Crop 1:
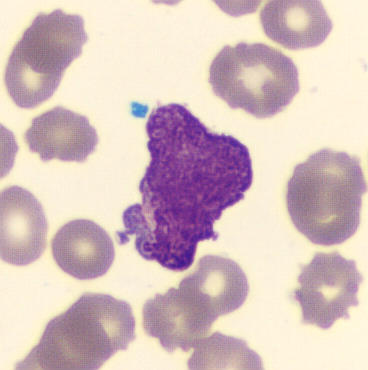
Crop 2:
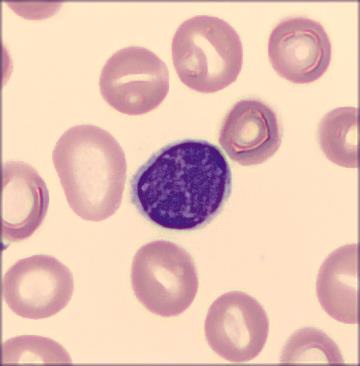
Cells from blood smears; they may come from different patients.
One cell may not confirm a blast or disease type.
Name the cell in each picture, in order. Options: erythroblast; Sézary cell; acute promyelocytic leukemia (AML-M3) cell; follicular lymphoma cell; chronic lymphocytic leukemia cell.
Crop 1: acute promyelocytic leukemia (AML-M3) cell
Crop 2: chronic lymphocytic leukemia cell